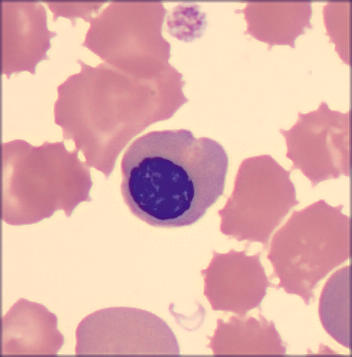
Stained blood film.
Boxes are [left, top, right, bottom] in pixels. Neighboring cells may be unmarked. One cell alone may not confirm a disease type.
Erythroblast: [121, 129, 228, 230]